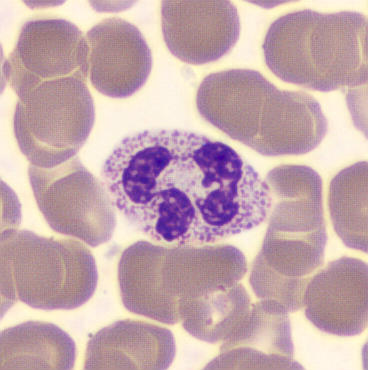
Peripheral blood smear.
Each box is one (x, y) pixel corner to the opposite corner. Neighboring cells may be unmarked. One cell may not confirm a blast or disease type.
(99, 124) to (269, 250): neutrophil